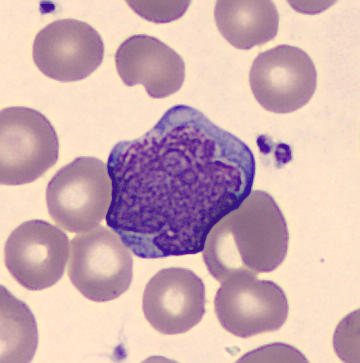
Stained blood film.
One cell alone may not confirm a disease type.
This is a lymphoblast.